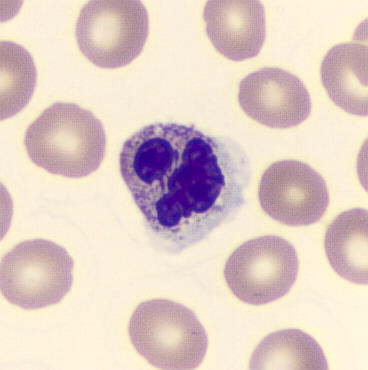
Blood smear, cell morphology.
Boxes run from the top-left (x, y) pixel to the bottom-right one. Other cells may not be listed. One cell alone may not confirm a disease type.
(117, 118) to (247, 256): neutrophil